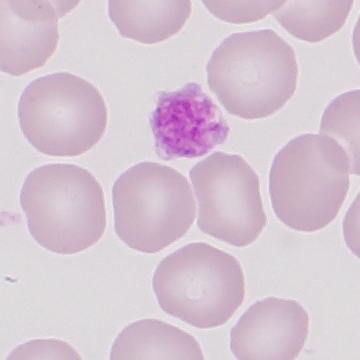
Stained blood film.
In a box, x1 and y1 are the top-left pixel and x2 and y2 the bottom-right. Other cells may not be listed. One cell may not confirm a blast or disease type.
Giant platelet: x1=148 y1=80 x2=229 y2=161